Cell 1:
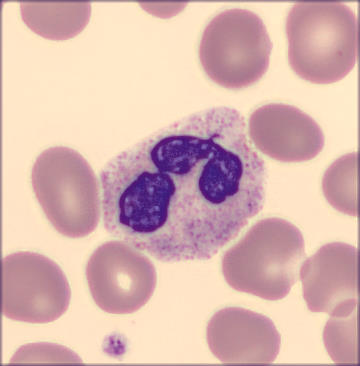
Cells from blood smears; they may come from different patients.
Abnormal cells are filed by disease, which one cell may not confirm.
Neutrophil.
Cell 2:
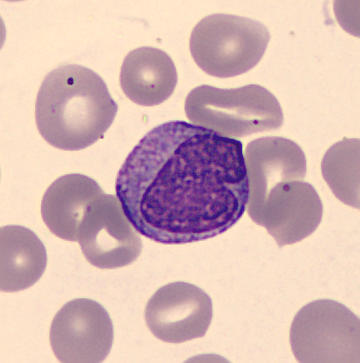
Metamyelocyte.
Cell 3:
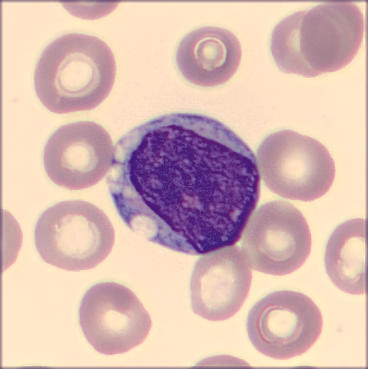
Lymphocyte.
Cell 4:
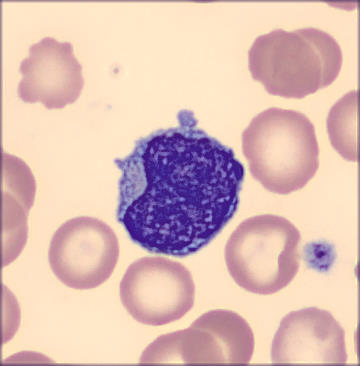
Follicular lymphoma cell.